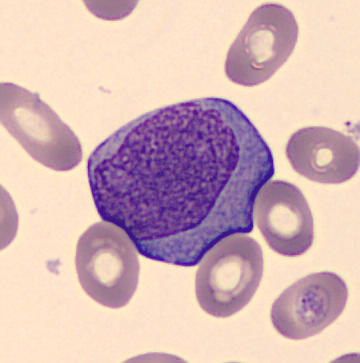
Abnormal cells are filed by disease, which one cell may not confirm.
Peripheral blood smear.
Classified as a myeloblast.